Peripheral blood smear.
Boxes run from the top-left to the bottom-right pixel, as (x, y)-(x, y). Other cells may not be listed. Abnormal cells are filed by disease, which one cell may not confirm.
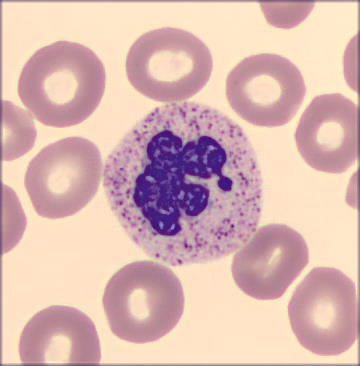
Neutrophil: (101, 100)-(264, 267)